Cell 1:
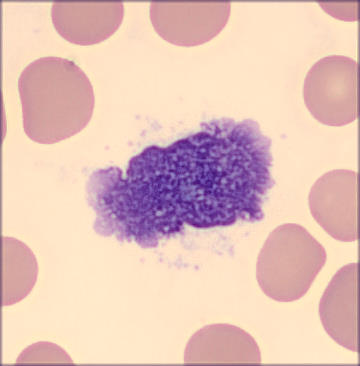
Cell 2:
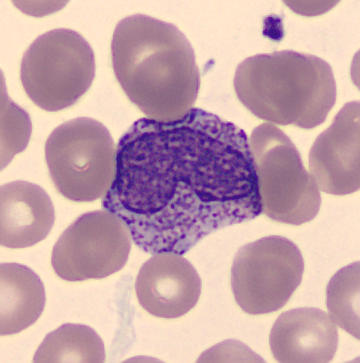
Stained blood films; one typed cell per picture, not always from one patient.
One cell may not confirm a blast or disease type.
Cell 1: lysed cell
Cell 2: metamyelocyte